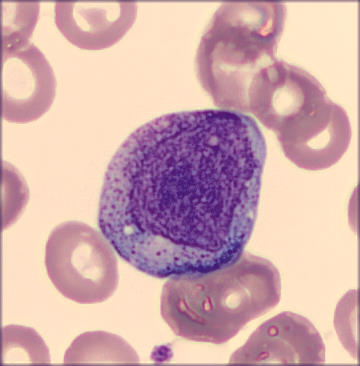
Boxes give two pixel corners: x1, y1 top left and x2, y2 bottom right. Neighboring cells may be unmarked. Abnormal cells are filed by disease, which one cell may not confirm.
Peripheral blood smear.
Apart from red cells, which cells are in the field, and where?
Promyelocyte: x1=94 y1=107 x2=268 y2=280